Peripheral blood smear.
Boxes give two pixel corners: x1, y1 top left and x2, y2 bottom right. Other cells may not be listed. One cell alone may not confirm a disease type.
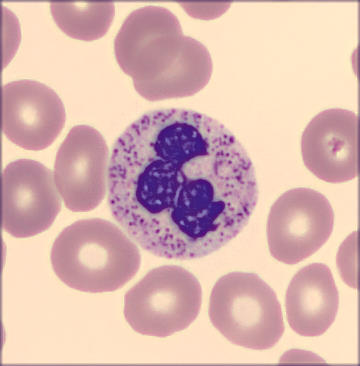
x1=106 y1=103 x2=258 y2=259: neutrophil